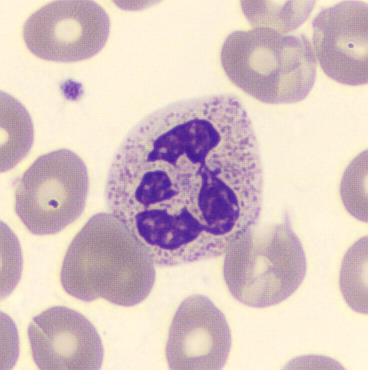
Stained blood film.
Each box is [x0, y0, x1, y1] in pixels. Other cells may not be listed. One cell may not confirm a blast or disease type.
[104, 91, 266, 268]: neutrophil